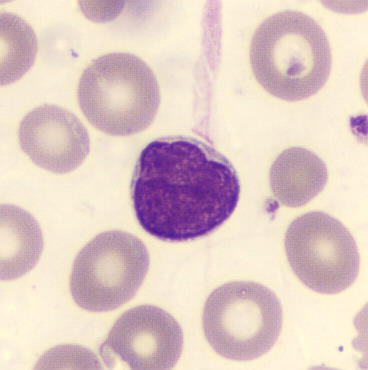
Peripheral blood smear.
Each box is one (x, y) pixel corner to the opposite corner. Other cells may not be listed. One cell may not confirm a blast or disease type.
(128, 134) to (241, 242): mantle cell lymphoma cell